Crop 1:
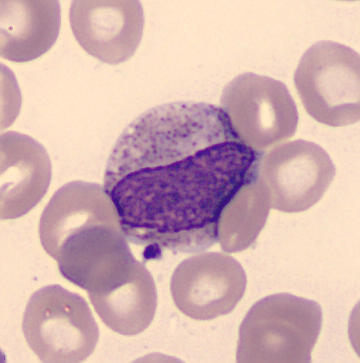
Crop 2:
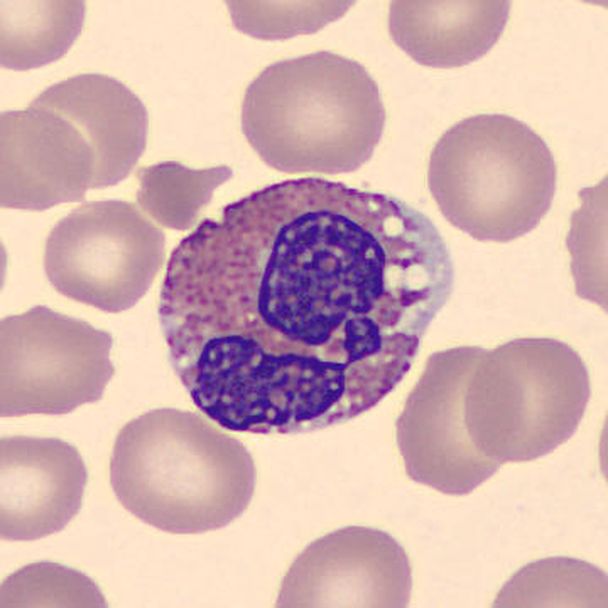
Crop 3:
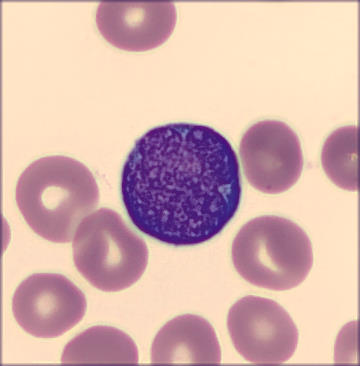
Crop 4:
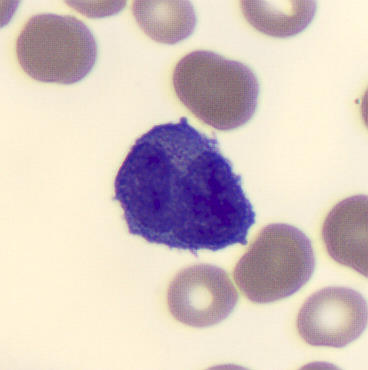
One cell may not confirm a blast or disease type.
Stained blood films; one typed cell per picture, not always from one patient.
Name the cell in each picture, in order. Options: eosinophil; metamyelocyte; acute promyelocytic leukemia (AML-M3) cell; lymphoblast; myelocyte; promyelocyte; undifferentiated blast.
Crop 1: myelocyte
Crop 2: eosinophil
Crop 3: lymphoblast
Crop 4: acute promyelocytic leukemia (AML-M3) cell